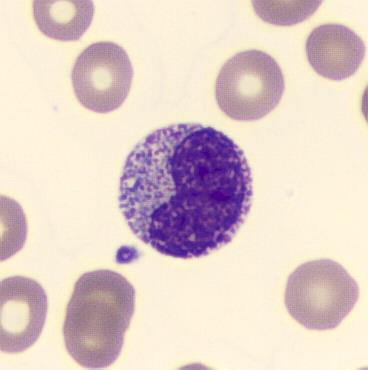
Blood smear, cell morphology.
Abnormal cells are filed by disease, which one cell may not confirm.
Classified as a metamyelocyte.